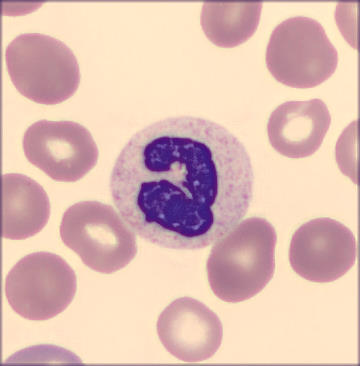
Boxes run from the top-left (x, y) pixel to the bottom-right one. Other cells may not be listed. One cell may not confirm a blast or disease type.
Blood smear, cell morphology.
Neutrophil: (109, 114) to (254, 253)